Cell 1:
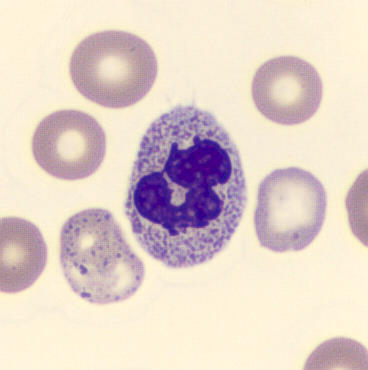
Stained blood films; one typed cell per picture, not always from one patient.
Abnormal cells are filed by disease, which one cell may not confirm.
Neutrophil.
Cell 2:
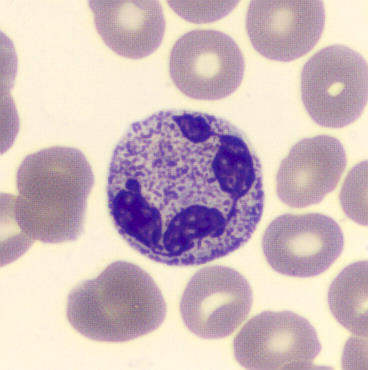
Neutrophil.
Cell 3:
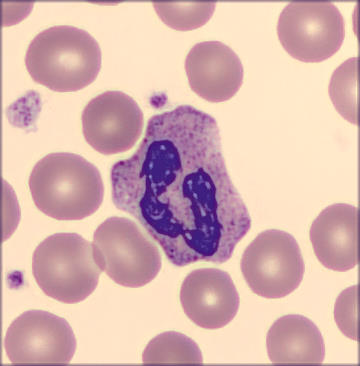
Neutrophil.
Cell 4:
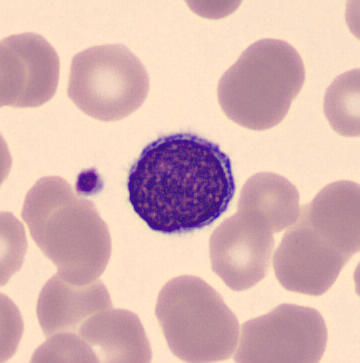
Marginal zone lymphoma cell.